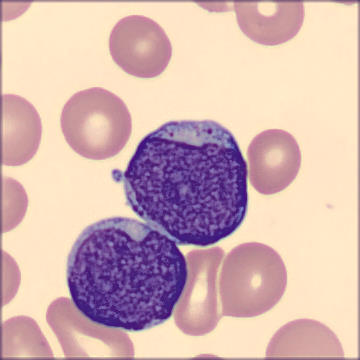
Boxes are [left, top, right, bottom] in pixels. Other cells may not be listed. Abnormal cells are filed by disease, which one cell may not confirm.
Microscope photo of a blood film.
Undifferentiated blast: [65, 215, 187, 332]
Undifferentiated blast: [125, 117, 248, 248]